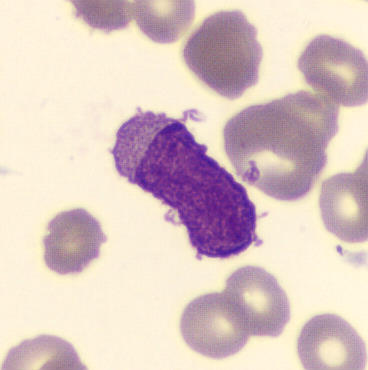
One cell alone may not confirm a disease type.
Blood smear, cell morphology.
Cell type: acute promyelocytic leukemia (AML-M3) cell.